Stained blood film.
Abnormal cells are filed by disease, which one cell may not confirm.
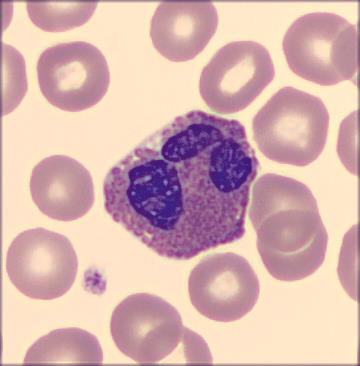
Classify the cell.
The cell is an eosinophil.